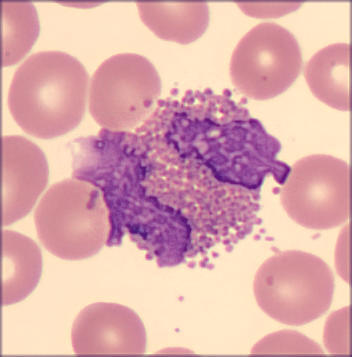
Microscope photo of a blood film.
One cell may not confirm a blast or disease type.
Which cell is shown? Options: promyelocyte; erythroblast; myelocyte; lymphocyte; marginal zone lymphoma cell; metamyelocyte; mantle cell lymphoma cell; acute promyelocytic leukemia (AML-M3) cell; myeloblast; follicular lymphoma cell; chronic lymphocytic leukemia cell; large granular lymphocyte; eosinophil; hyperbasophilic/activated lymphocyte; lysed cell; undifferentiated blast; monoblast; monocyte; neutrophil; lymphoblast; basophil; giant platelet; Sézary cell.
Eosinophil.